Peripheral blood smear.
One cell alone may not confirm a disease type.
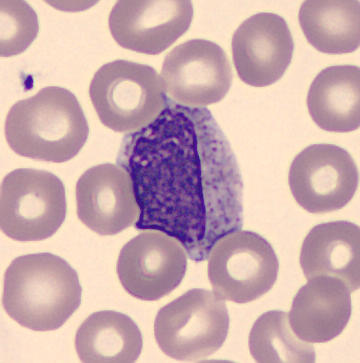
The cell is a myelocyte.